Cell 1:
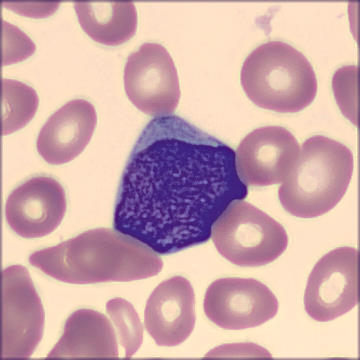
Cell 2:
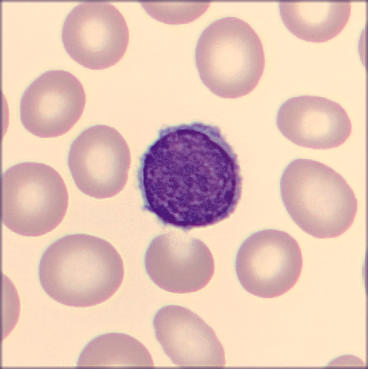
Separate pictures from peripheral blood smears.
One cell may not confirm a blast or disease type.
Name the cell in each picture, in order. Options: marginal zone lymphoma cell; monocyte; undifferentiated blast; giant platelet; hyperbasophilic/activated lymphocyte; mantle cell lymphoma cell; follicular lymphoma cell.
Cell 1: undifferentiated blast
Cell 2: marginal zone lymphoma cell